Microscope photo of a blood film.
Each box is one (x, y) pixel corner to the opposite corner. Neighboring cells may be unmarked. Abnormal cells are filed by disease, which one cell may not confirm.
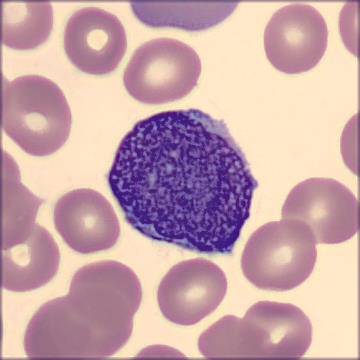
(105, 107) to (258, 255): acute promyelocytic leukemia (AML-M3) cell